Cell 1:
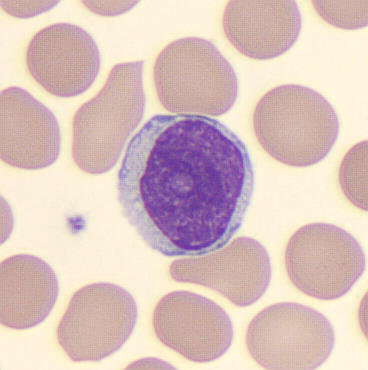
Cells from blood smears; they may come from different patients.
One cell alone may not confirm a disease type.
Mantle cell lymphoma cell.
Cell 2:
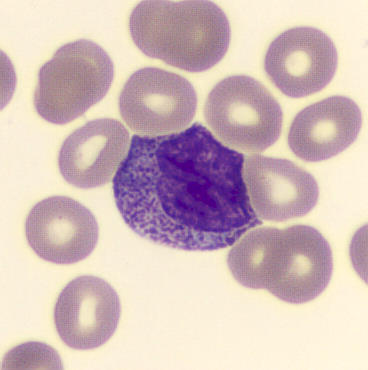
Myelocyte.
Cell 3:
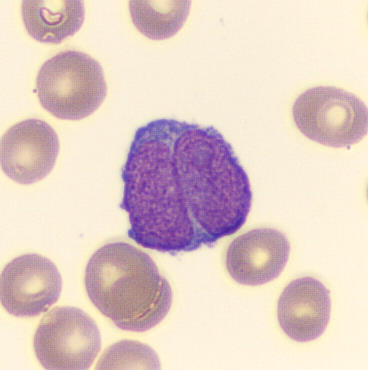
Acute promyelocytic leukemia (AML-M3) cell.